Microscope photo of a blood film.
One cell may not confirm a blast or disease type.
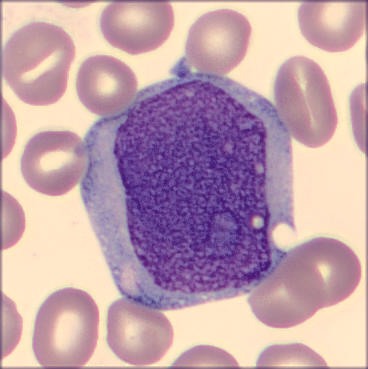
Monoblast.